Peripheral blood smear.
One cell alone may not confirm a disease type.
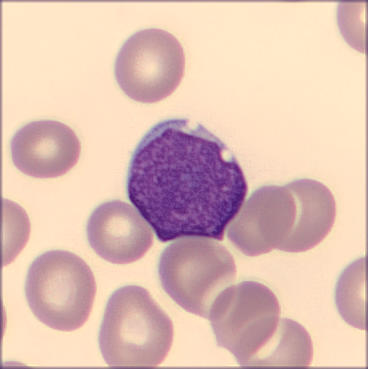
Cell type: lymphoblast.